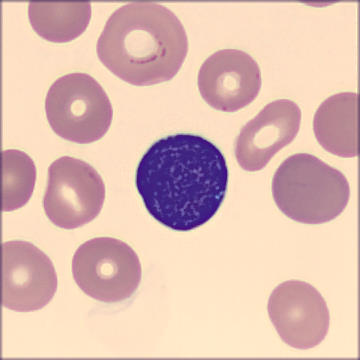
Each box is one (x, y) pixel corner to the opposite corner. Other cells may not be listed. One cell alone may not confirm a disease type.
Microscope photo of a blood film.
(134, 131) to (230, 233): lymphoblast